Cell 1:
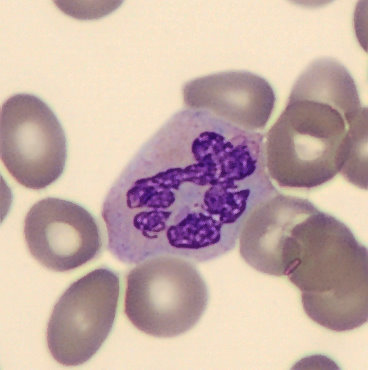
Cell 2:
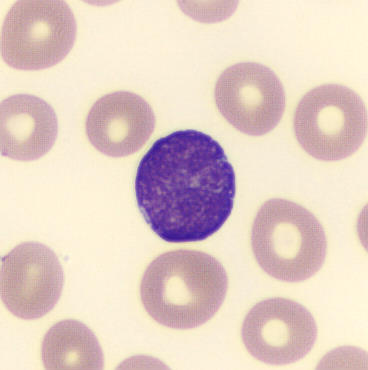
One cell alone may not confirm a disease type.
Stained blood films; one typed cell per picture, not always from one patient.
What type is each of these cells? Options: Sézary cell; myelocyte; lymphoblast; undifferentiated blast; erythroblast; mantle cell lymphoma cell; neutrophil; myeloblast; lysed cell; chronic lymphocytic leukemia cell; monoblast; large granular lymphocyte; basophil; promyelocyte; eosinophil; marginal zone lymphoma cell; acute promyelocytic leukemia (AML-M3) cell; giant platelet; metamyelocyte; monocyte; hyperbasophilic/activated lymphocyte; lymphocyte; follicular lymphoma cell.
Cell 1: neutrophil
Cell 2: mantle cell lymphoma cell